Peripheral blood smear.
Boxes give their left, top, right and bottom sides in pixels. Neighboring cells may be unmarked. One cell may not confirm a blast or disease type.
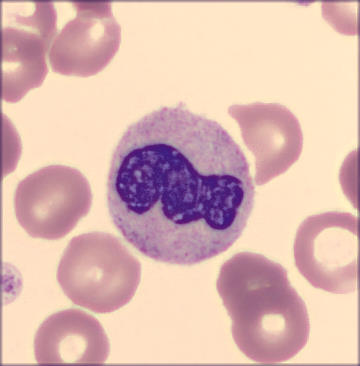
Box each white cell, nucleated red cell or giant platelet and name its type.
Neutrophil: left=103, top=106, right=254, bottom=267